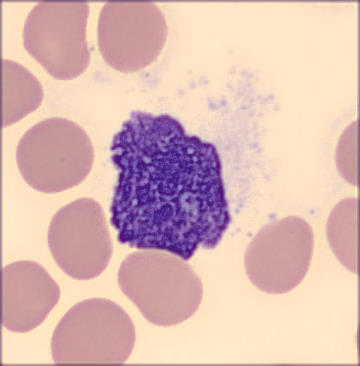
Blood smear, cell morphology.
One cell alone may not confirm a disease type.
The cell is a lysed cell.